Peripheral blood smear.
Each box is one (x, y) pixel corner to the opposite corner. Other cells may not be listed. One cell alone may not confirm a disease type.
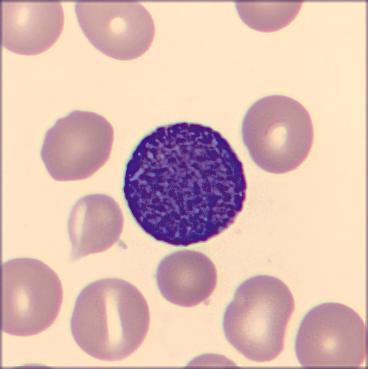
Basophil: (122, 118) to (248, 247)